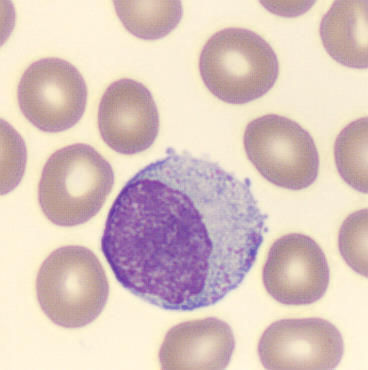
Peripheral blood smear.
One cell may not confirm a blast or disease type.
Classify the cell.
Large granular lymphocyte.